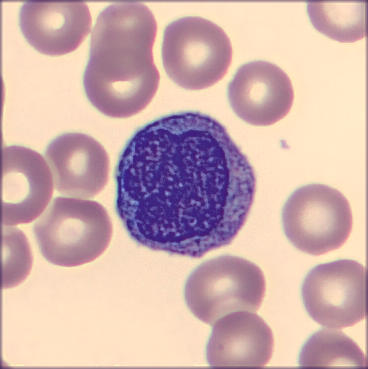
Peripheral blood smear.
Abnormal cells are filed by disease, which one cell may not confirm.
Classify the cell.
Monocyte.